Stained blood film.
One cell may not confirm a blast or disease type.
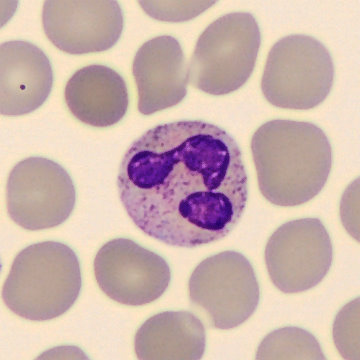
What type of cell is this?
Neutrophil.